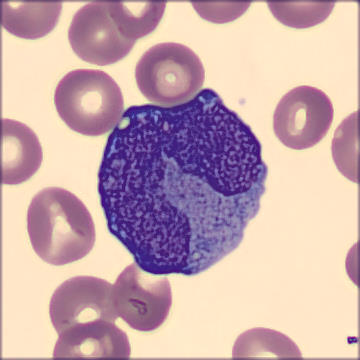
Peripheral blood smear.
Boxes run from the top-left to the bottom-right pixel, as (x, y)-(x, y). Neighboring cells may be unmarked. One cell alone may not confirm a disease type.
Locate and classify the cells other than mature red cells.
Acute promyelocytic leukemia (AML-M3) cell: (96, 86)-(267, 279)